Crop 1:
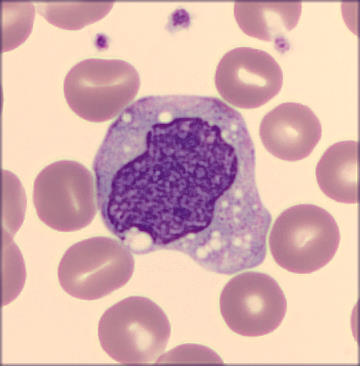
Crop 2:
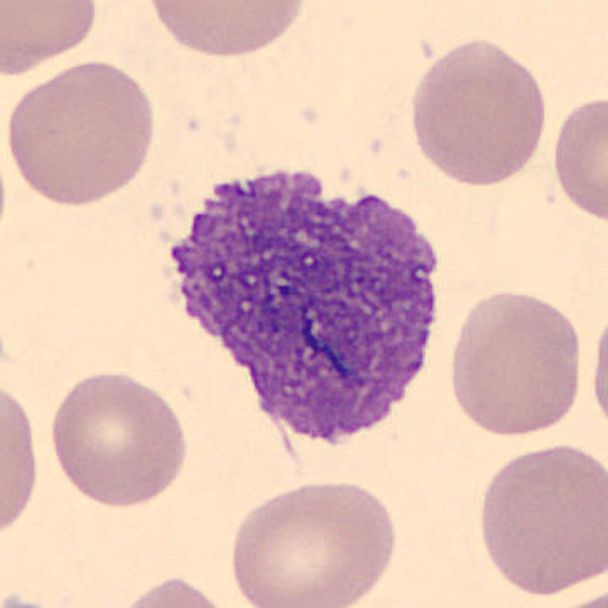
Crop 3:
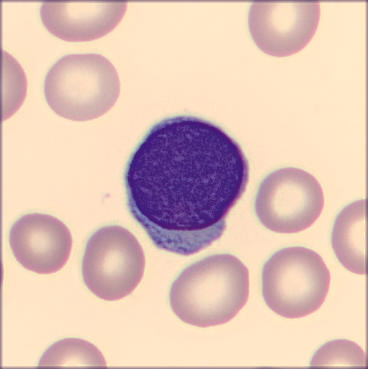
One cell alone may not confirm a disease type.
Stained blood films; one typed cell per picture, not always from one patient.
Crop 1: monocyte
Crop 2: lysed cell
Crop 3: Sézary cell